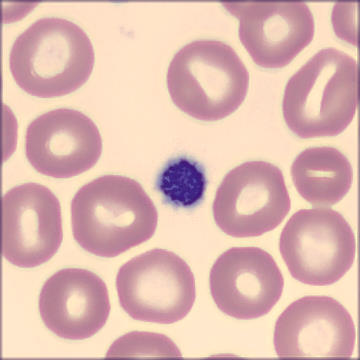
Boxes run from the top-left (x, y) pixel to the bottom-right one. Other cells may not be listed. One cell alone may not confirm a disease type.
Peripheral blood smear.
Giant platelet: (145, 147) to (221, 218)